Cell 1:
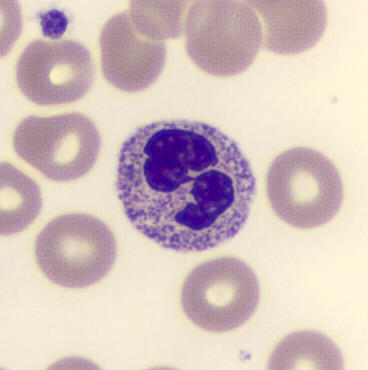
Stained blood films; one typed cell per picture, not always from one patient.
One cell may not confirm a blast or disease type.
Neutrophil.
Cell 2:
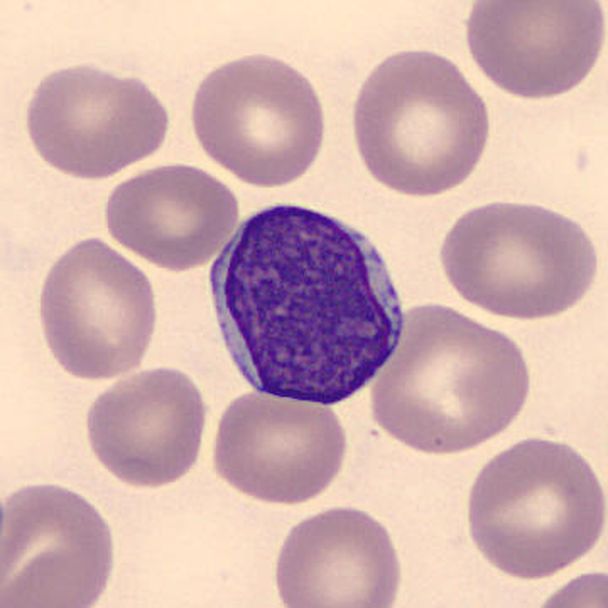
Marginal zone lymphoma cell.
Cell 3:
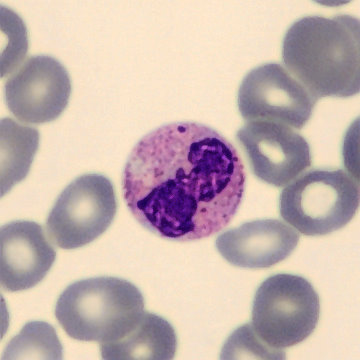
Neutrophil.
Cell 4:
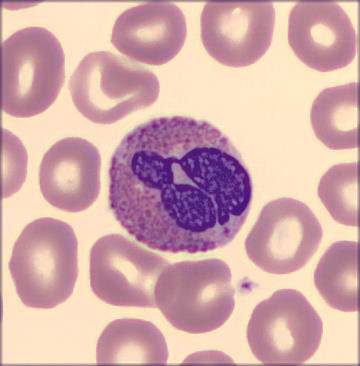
Eosinophil.
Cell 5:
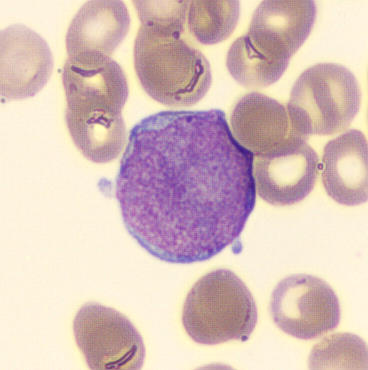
Acute promyelocytic leukemia (AML-M3) cell.
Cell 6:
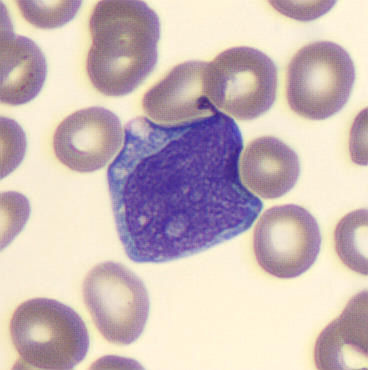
Myeloblast.